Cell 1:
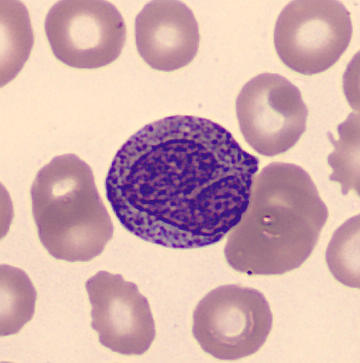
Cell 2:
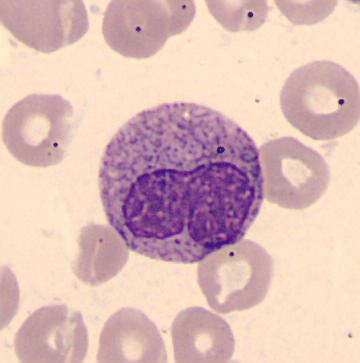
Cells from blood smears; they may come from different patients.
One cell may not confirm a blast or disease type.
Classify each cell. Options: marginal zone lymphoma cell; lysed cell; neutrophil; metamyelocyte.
Cell 1: metamyelocyte
Cell 2: metamyelocyte